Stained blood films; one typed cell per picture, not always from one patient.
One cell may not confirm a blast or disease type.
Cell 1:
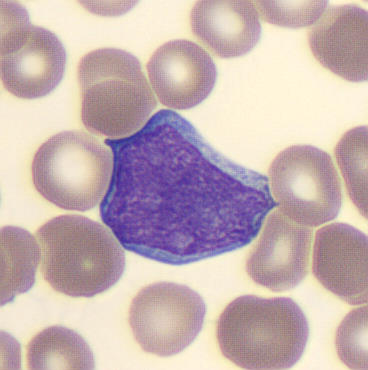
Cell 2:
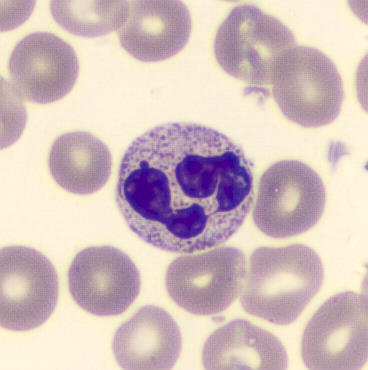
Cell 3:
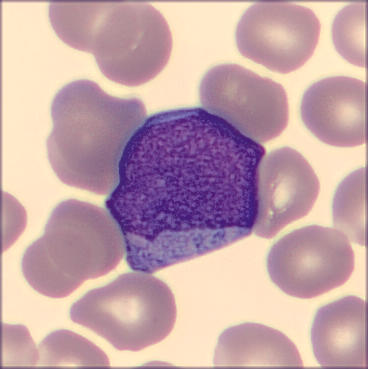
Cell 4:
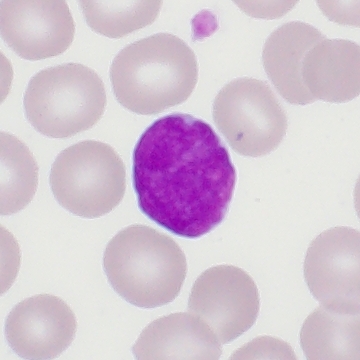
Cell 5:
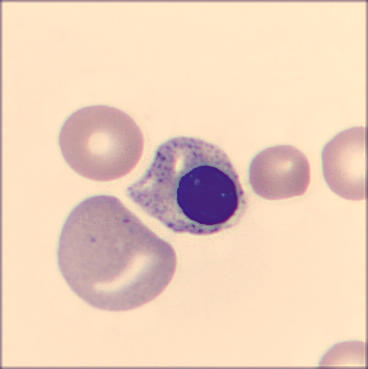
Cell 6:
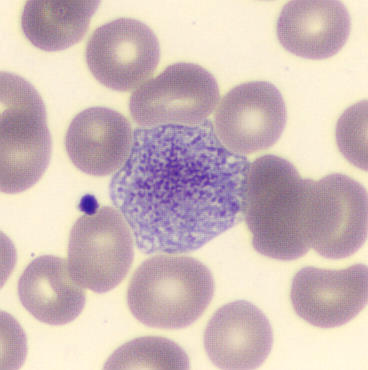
Cell 1: undifferentiated blast
Cell 2: neutrophil
Cell 3: myeloblast
Cell 4: follicular lymphoma cell
Cell 5: erythroblast
Cell 6: giant platelet